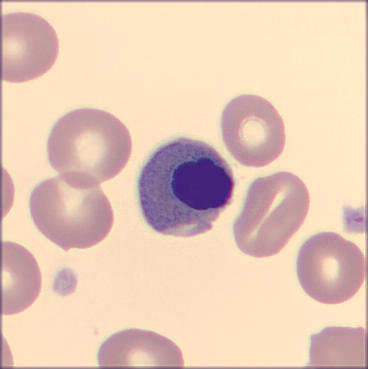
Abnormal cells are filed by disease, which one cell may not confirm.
Peripheral blood smear.
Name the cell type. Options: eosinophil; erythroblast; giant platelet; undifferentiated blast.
This is an erythroblast.